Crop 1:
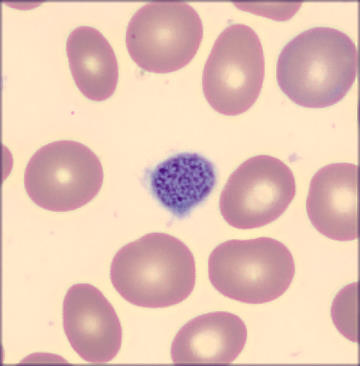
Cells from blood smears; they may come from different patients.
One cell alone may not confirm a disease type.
Giant platelet.
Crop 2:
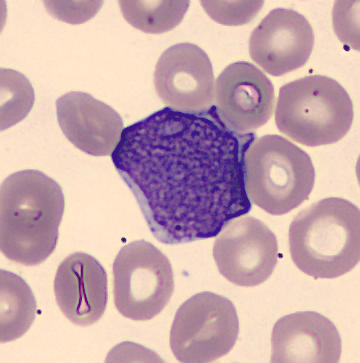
Undifferentiated blast.
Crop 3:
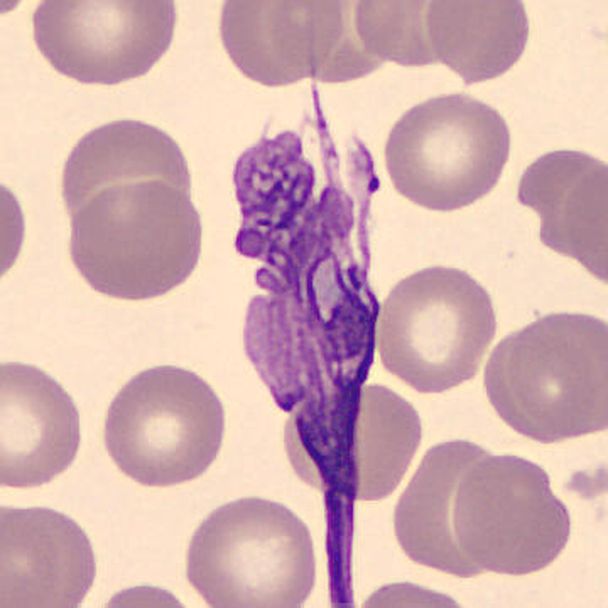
Lysed cell.